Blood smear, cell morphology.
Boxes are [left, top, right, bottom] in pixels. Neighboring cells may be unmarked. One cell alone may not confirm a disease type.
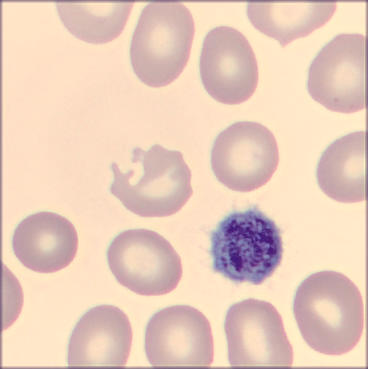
Giant platelet: [206, 206, 285, 286]